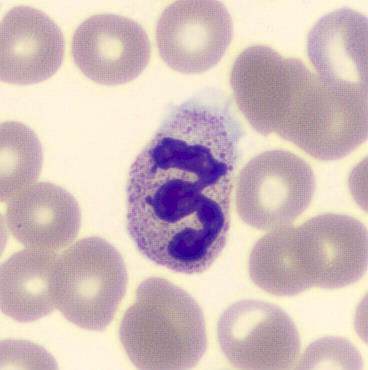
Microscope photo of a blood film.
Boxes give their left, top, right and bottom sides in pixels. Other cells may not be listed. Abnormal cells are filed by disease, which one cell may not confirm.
Neutrophil: left=123, top=101, right=240, bottom=276